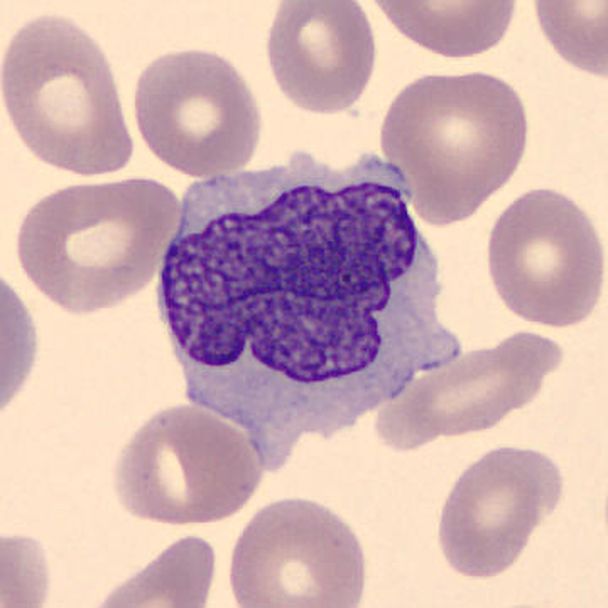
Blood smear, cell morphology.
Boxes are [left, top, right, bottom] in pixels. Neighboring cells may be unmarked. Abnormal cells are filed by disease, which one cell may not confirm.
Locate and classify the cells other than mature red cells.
Monocyte: [154, 148, 445, 476]